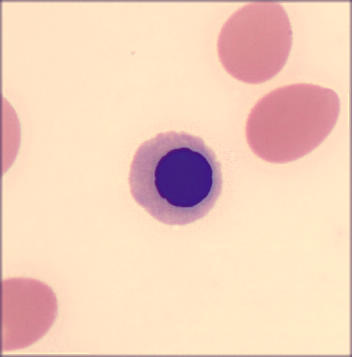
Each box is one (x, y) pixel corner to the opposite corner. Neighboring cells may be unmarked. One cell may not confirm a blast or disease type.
Microscope photo of a blood film.
(128, 129) to (223, 226): erythroblast